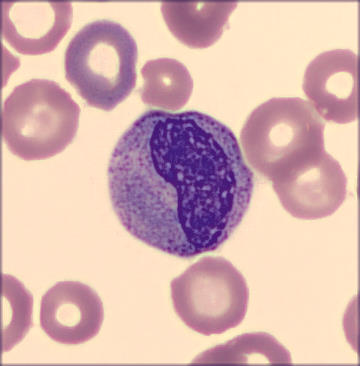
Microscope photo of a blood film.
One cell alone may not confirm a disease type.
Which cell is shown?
The cell is a metamyelocyte.